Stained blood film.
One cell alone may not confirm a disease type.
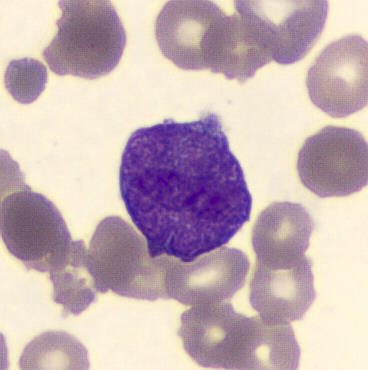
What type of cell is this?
This is an acute promyelocytic leukemia (AML-M3) cell.